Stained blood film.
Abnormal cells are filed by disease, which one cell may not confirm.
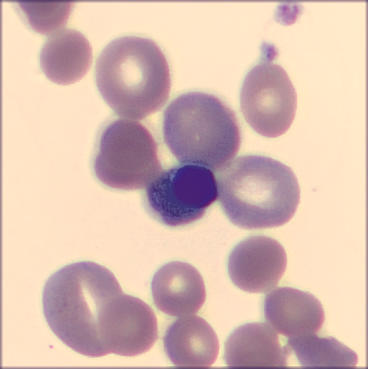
Erythroblast.